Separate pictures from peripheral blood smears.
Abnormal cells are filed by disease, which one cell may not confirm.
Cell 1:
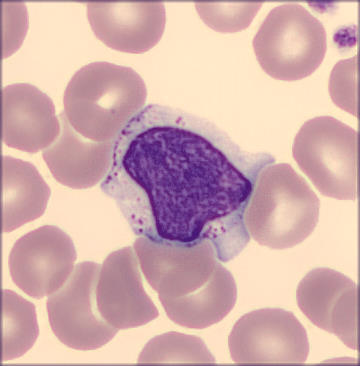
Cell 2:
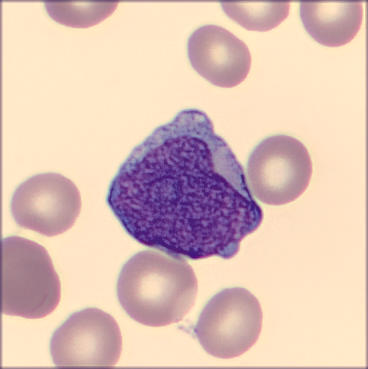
Cell 1: large granular lymphocyte
Cell 2: myeloblast